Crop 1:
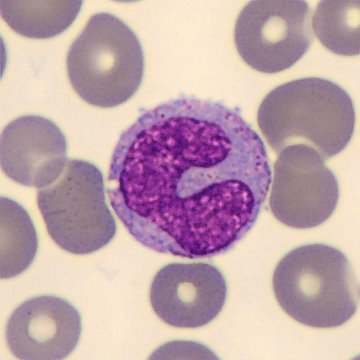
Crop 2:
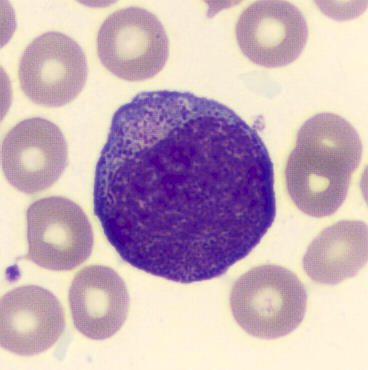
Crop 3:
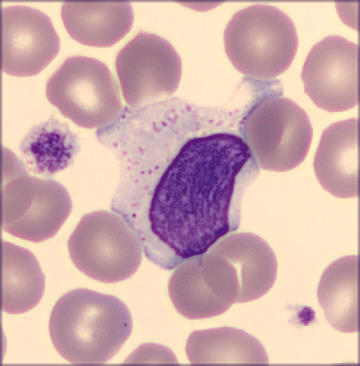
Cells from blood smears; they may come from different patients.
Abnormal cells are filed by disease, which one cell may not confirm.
Crop 1: monocyte
Crop 2: promyelocyte
Crop 3: large granular lymphocyte